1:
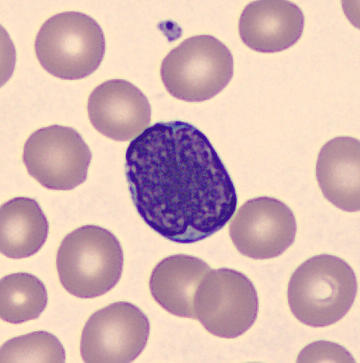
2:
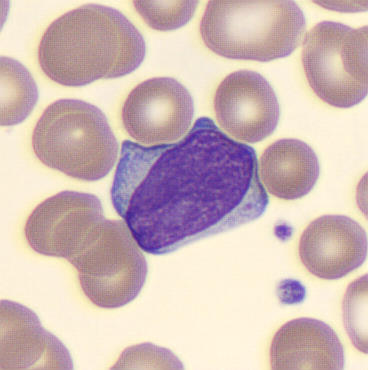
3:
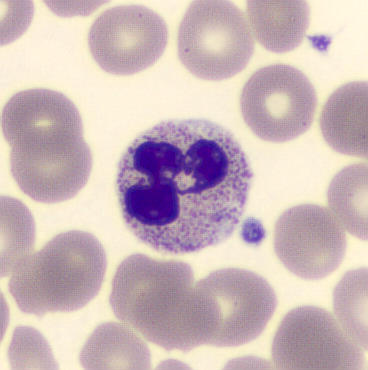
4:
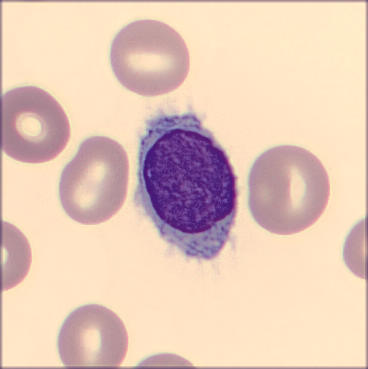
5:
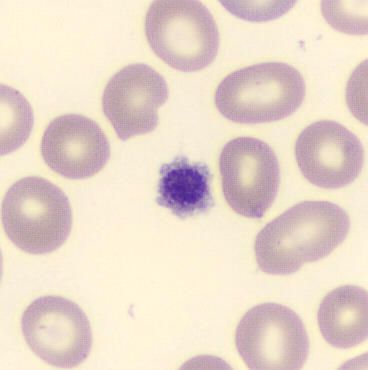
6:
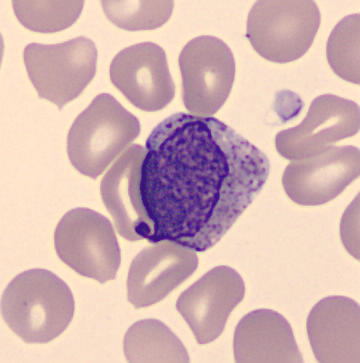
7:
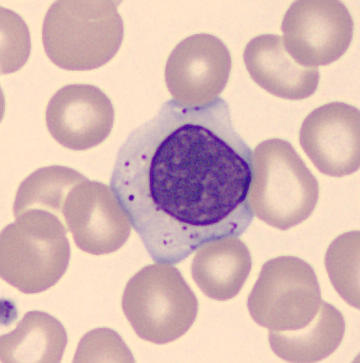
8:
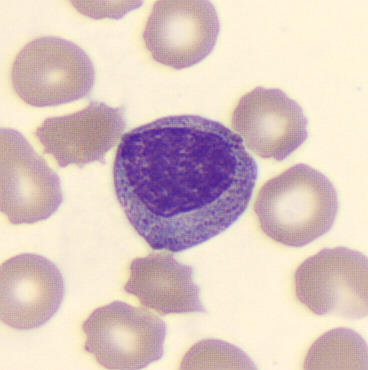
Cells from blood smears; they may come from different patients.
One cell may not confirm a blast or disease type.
1: lymphoblast
2: lymphoblast
3: neutrophil
4: marginal zone lymphoma cell
5: giant platelet
6: myelocyte
7: large granular lymphocyte
8: myelocyte